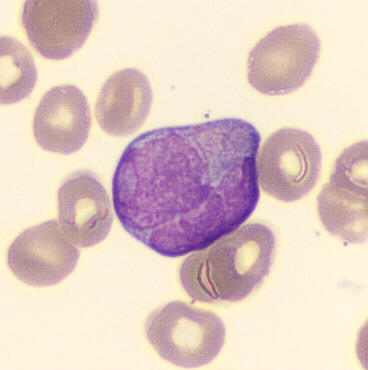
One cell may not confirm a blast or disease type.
Peripheral blood smear.
Classified as an acute promyelocytic leukemia (AML-M3) cell.